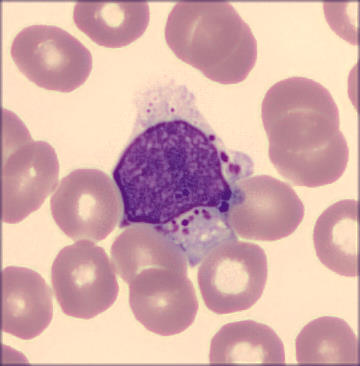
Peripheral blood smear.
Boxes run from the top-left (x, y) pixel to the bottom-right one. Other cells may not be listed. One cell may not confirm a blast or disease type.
(111, 80) to (237, 269): large granular lymphocyte